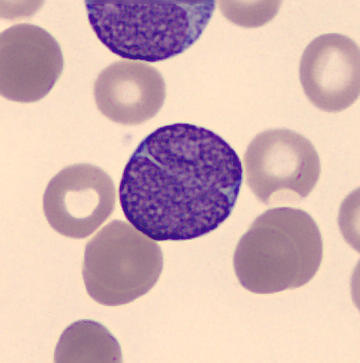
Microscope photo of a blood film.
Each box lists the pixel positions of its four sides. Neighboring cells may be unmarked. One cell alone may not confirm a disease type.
left=117, top=121, right=243, bottom=244: myeloblast